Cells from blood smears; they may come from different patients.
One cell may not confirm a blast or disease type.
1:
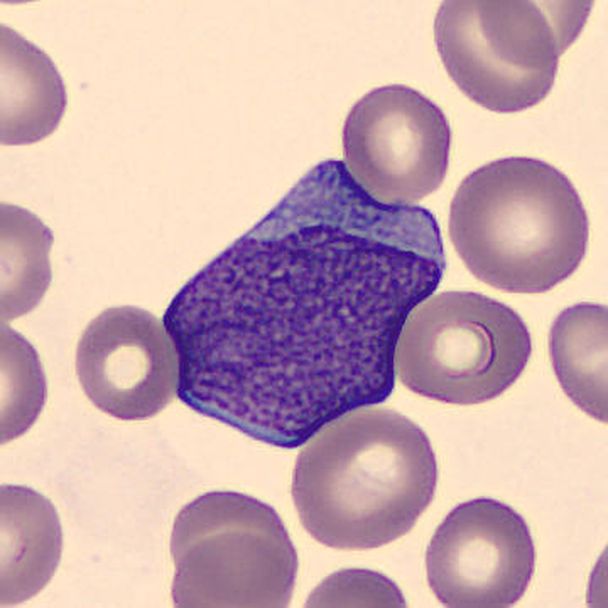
Myeloblast.
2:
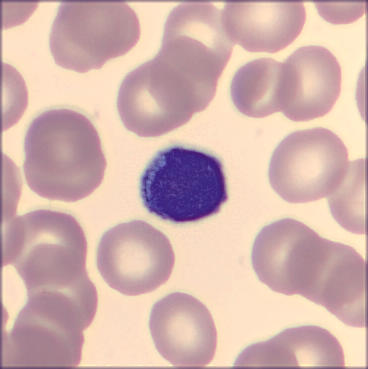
Lymphocyte.